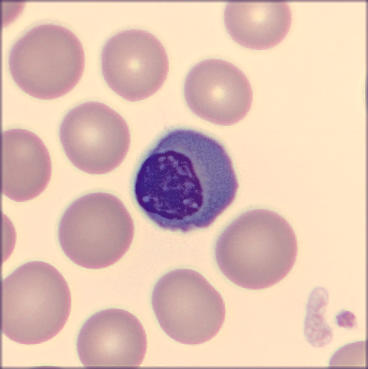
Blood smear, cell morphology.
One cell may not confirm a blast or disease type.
Erythroblast.